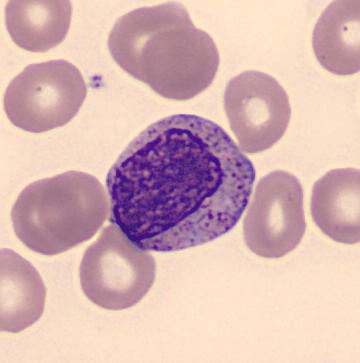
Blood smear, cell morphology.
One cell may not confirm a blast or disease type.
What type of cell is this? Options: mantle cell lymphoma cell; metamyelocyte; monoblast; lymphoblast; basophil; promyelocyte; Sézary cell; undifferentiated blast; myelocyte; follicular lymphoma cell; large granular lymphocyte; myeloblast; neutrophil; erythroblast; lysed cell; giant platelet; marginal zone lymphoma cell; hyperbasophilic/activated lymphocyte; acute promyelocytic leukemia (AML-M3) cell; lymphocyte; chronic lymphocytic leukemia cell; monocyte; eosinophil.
The cell is a myelocyte.